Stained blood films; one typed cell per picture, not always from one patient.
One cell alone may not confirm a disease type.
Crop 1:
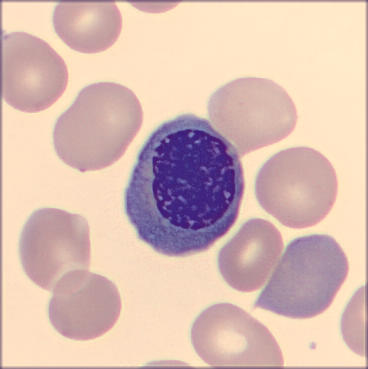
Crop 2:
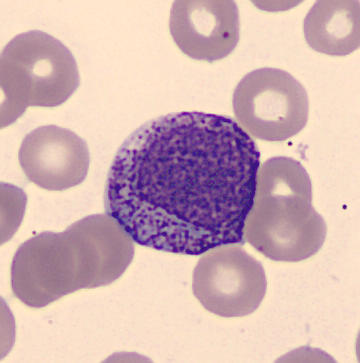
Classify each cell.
Crop 1: erythroblast
Crop 2: promyelocyte